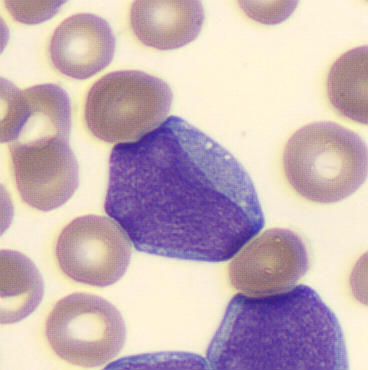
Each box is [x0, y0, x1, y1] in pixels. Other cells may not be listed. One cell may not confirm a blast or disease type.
Microscope photo of a blood film.
Myeloblast: [100, 112, 267, 266]